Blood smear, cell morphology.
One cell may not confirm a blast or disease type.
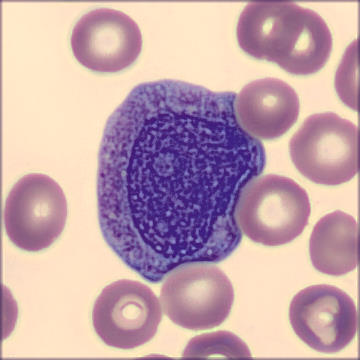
Cell type: acute promyelocytic leukemia (AML-M3) cell.